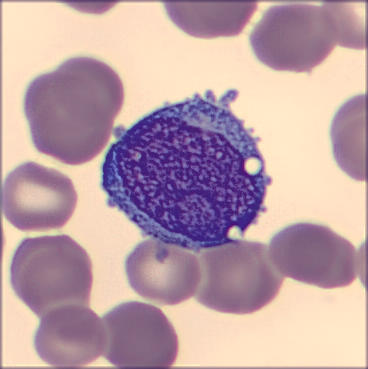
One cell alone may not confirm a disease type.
Microscope photo of a blood film.
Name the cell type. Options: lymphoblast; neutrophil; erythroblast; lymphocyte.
The cell is a lymphoblast.